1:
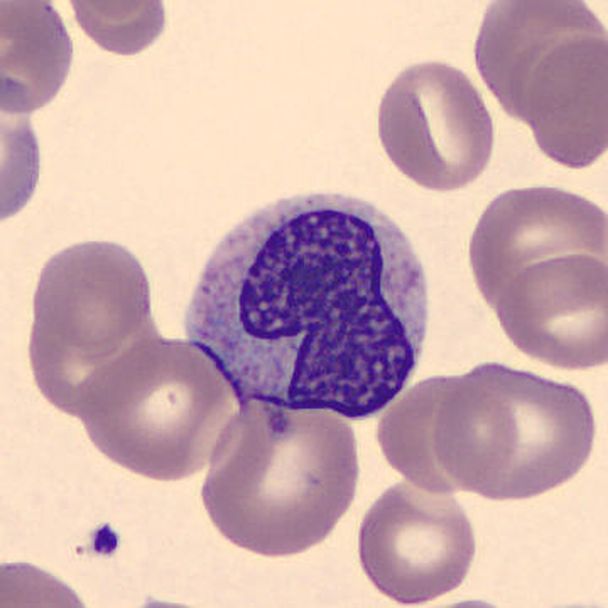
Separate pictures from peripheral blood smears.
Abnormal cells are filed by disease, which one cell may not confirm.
Monocyte.
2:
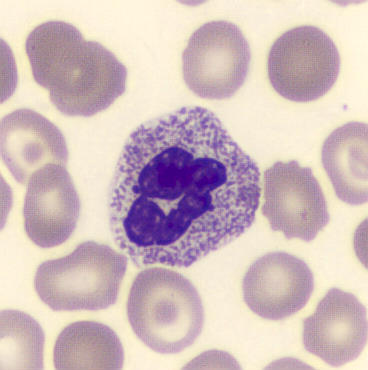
Neutrophil.
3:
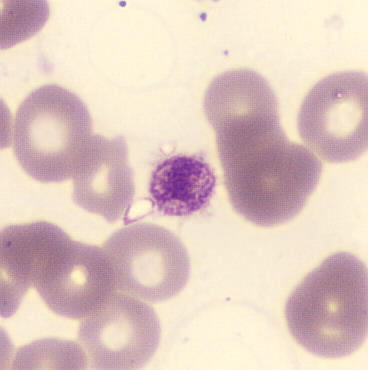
Giant platelet.